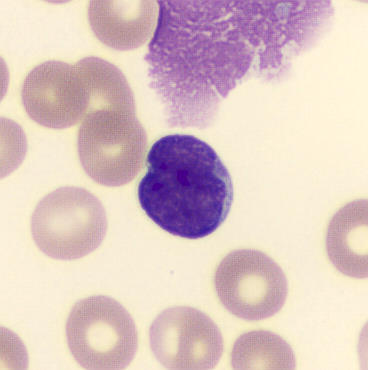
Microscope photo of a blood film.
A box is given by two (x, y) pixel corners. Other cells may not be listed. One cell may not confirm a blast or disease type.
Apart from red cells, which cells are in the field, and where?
Mantle cell lymphoma cell: (135, 132)-(237, 240)
Lysed cell: (146, 5)-(311, 123)